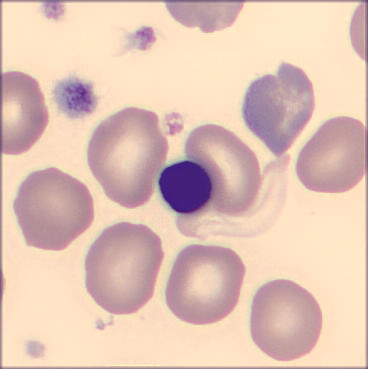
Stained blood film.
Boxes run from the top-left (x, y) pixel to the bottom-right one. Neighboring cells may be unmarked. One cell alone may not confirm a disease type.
(163, 122) to (263, 222): erythroblast